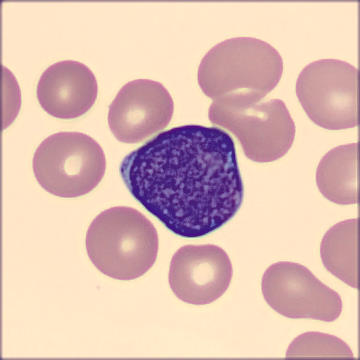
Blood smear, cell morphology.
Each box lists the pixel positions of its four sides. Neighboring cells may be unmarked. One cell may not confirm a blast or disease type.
left=120, top=121, right=246, bottom=238: undifferentiated blast